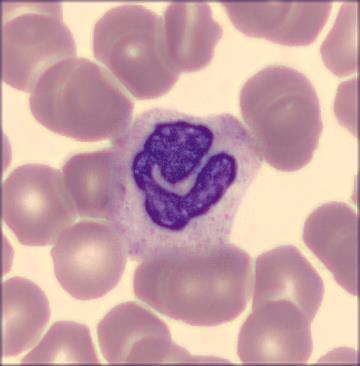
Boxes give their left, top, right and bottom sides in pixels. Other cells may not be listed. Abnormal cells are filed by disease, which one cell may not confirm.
Stained blood film.
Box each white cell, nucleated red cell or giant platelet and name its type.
Neutrophil: left=118, top=106, right=260, bottom=261